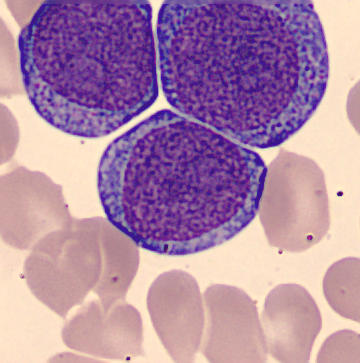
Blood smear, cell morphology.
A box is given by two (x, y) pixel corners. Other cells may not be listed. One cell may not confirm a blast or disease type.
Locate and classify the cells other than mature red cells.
Monoblast: (20, 0)-(162, 124)
Monoblast: (96, 109)-(267, 258)
Monoblast: (155, 0)-(331, 150)
3 cells are marked: monoblast (3).